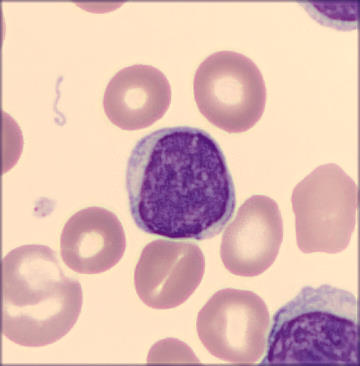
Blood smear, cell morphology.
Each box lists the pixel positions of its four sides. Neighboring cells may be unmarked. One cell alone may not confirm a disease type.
Chronic lymphocytic leukemia cell: left=125, top=125, right=236, bottom=240